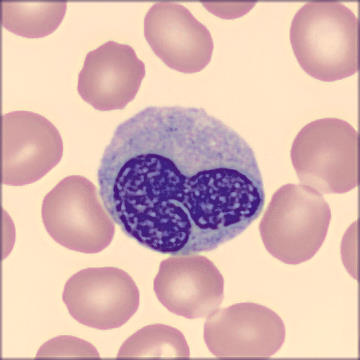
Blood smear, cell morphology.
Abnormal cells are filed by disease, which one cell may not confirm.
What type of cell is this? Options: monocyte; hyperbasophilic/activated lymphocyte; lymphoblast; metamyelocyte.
The cell is a monocyte.